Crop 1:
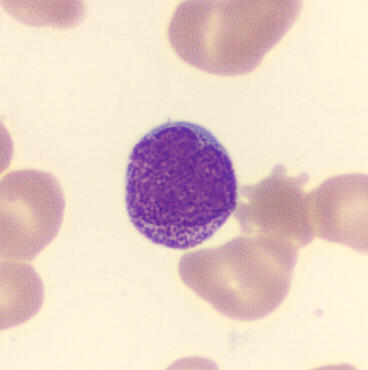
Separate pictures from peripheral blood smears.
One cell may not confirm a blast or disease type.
Acute promyelocytic leukemia (AML-M3) cell.
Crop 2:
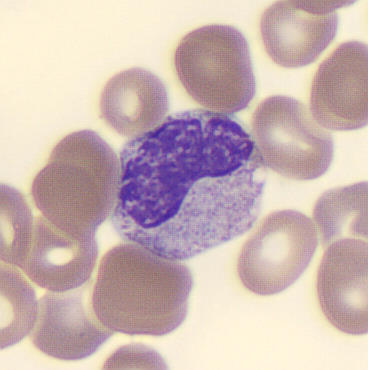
Metamyelocyte.